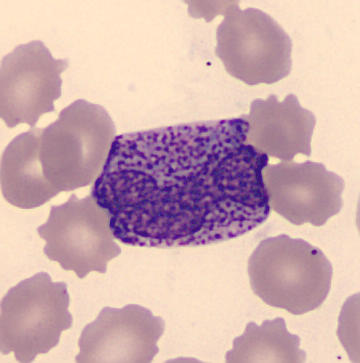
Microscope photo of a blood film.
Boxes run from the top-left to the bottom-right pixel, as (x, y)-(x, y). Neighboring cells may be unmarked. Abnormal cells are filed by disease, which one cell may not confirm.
(91, 116)-(272, 250): promyelocyte